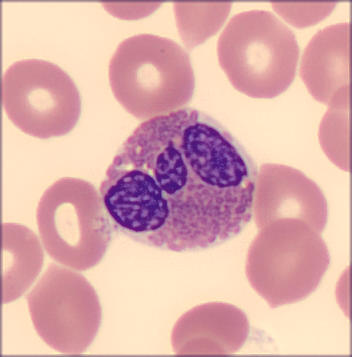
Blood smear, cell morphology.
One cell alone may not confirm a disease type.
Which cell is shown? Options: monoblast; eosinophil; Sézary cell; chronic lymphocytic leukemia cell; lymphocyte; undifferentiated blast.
Eosinophil.